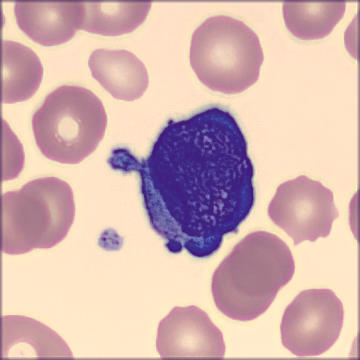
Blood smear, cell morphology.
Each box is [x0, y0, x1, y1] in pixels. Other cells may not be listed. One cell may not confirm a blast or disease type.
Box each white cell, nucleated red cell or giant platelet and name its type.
Lymphoblast: [140, 104, 257, 259]